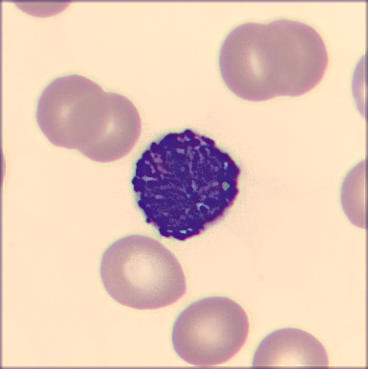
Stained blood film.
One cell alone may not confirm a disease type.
Basophil.